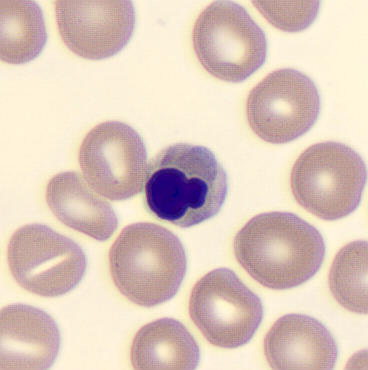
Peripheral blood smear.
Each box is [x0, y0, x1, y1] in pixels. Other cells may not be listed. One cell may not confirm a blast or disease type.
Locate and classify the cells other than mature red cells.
Erythroblast: [141, 141, 231, 230]